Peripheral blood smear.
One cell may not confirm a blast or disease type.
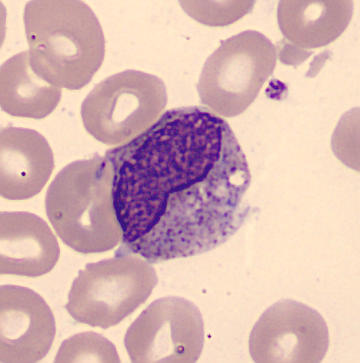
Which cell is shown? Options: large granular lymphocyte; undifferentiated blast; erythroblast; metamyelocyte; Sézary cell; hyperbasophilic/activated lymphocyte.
The cell is a metamyelocyte.